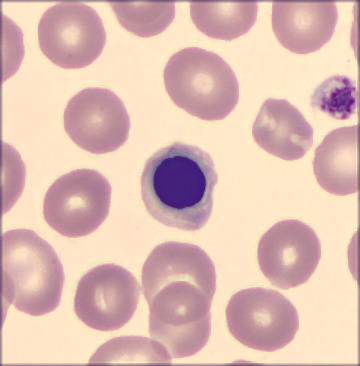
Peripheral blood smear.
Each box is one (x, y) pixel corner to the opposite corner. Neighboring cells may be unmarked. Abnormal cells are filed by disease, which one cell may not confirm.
Erythroblast: (137, 139) to (219, 231)